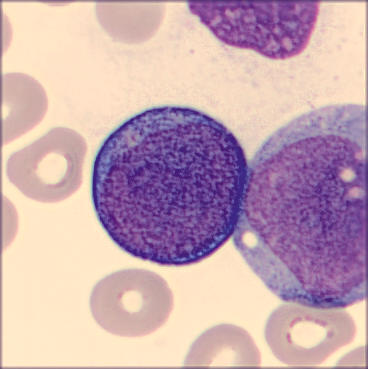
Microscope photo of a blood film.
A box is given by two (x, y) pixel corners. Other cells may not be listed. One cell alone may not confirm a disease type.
(87, 103)-(251, 269): monoblast
(235, 102)-(366, 311): monoblast